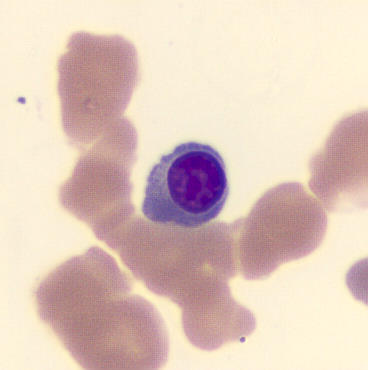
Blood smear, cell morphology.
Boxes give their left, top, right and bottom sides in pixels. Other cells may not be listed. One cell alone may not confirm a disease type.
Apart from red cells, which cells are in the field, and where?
Erythroblast: left=142, top=135, right=231, bottom=229